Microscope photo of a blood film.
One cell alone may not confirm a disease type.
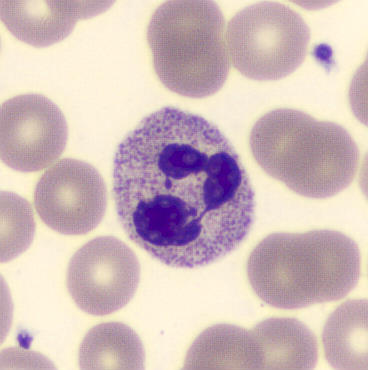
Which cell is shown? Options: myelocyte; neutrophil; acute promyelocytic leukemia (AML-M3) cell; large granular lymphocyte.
Neutrophil.